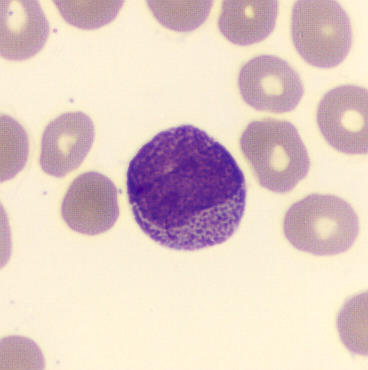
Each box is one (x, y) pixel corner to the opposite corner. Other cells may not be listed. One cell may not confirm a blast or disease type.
Blood smear, cell morphology.
Acute promyelocytic leukemia (AML-M3) cell: (124, 121) to (250, 254)